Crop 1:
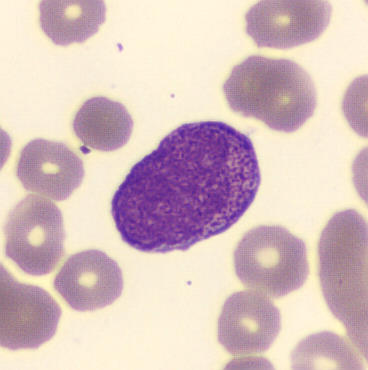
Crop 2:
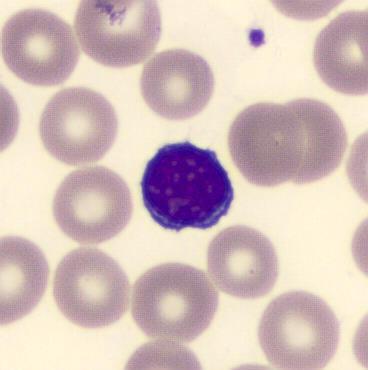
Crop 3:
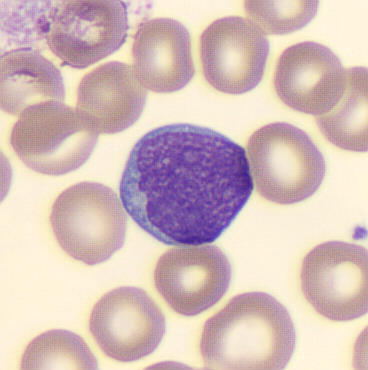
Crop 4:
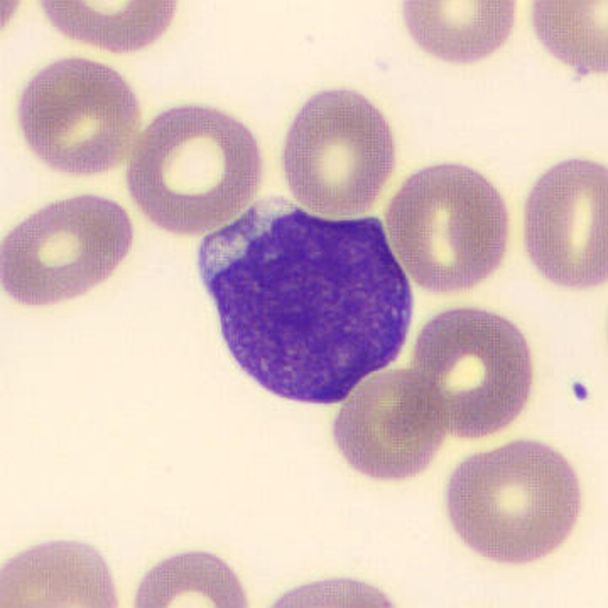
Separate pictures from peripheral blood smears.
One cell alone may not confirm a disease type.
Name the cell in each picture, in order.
Crop 1: acute promyelocytic leukemia (AML-M3) cell
Crop 2: lymphocyte
Crop 3: lymphoblast
Crop 4: undifferentiated blast